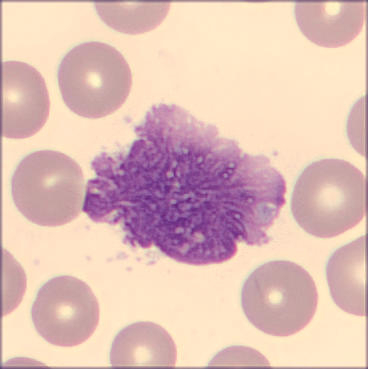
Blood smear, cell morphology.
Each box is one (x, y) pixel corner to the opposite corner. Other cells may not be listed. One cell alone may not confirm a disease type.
Lysed cell: (81, 103) to (281, 269)